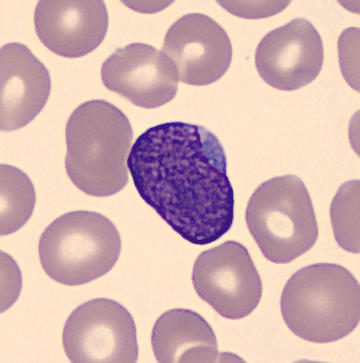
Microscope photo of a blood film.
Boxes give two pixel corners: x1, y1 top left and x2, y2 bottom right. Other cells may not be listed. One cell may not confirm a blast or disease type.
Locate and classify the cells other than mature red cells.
Lymphoblast: x1=126 y1=118 x2=236 y2=245